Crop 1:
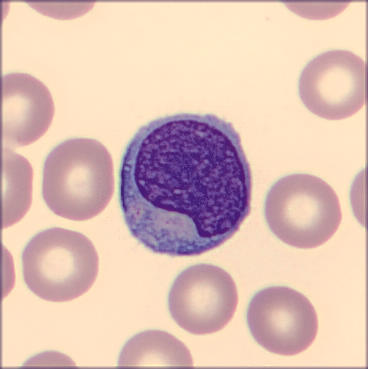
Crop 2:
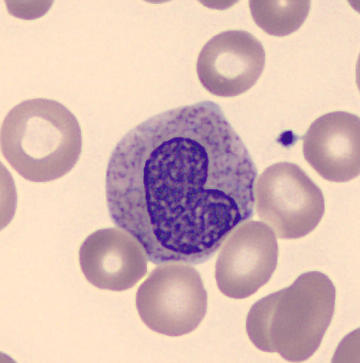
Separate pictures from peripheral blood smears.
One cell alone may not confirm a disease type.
Crop 1: hyperbasophilic/activated lymphocyte
Crop 2: metamyelocyte